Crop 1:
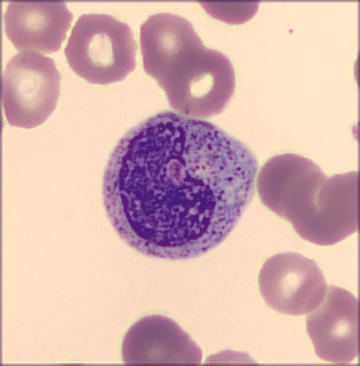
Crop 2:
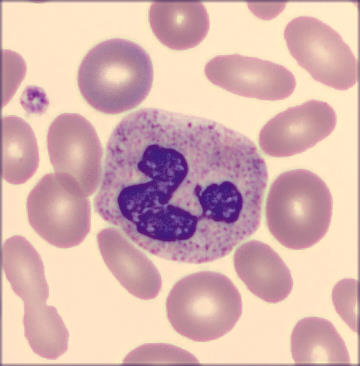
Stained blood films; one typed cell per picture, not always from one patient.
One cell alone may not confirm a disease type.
Crop 1: metamyelocyte
Crop 2: neutrophil